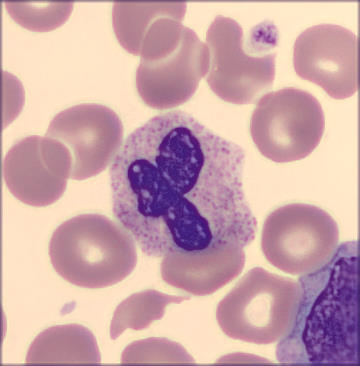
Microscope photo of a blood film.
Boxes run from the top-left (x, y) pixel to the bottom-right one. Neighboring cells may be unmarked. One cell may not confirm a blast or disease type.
Neutrophil: (109, 111) to (255, 269)